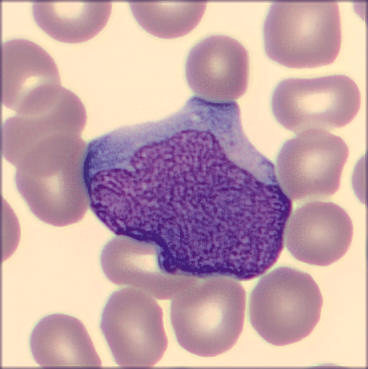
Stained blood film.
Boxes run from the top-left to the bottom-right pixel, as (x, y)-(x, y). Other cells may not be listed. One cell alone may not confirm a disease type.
Myeloblast: (78, 96)-(293, 282)